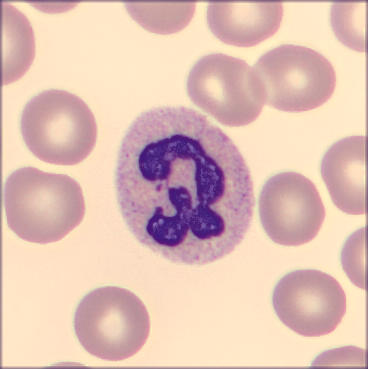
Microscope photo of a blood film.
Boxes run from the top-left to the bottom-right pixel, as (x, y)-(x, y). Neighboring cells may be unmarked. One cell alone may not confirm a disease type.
Neutrophil: (112, 106)-(255, 266)